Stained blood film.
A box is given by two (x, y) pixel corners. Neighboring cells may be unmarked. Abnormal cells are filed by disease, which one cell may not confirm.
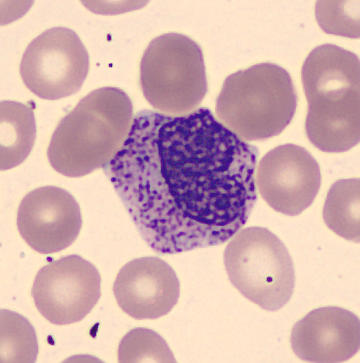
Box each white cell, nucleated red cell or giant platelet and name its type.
Metamyelocyte: (105, 102)-(260, 254)